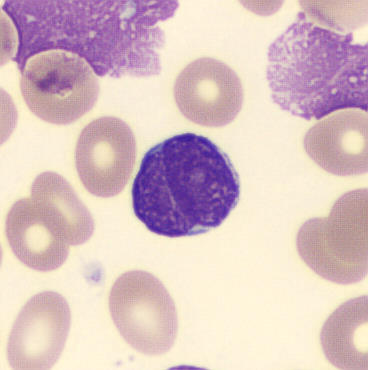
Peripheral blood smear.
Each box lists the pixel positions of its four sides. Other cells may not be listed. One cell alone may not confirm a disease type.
3 cells are marked: lysed cell (2) and mantle cell lymphoma cell (1).
Lysed cell: left=16, top=2, right=202, bottom=81
Mantle cell lymphoma cell: left=129, top=128, right=242, bottom=239
Lysed cell: left=258, top=22, right=360, bottom=128